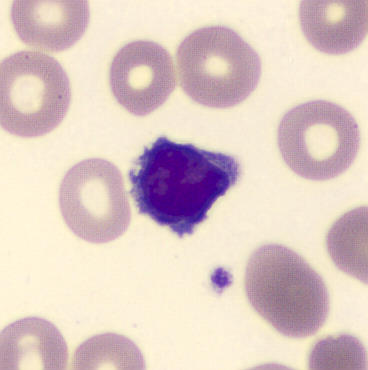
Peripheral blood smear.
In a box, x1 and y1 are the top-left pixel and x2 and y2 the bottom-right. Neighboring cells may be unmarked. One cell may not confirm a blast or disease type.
Lymphocyte: x1=127 y1=135 x2=242 y2=237